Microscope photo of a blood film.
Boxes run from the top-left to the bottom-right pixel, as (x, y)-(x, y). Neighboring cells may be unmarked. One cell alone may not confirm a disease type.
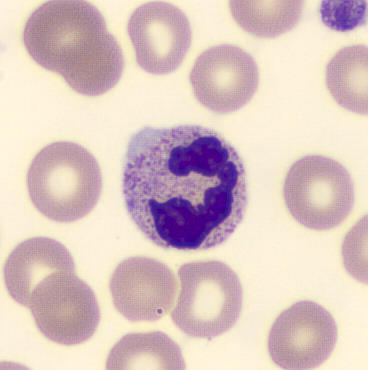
(119, 121)-(251, 254): neutrophil